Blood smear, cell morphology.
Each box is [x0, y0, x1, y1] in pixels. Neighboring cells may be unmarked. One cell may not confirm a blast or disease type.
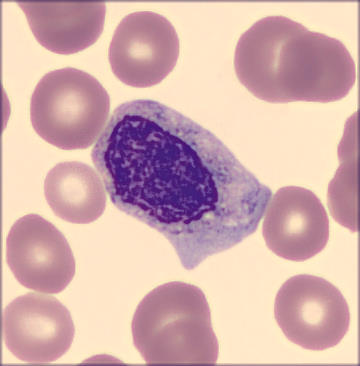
Myelocyte: [90, 98, 272, 270]